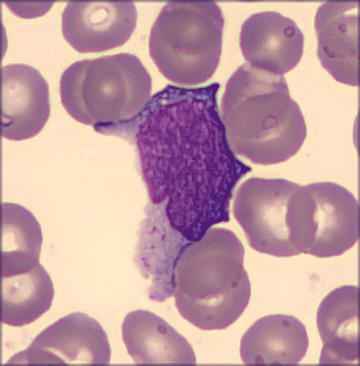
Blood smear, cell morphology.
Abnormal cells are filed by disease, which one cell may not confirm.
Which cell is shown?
The cell is a hyperbasophilic/activated lymphocyte.